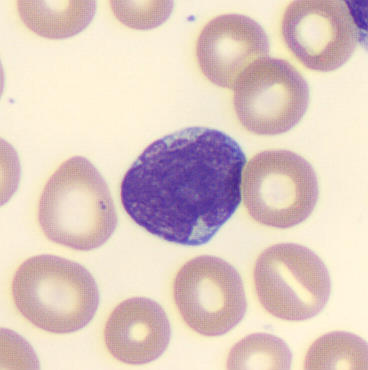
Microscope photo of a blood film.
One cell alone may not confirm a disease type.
Classified as a lymphoblast.